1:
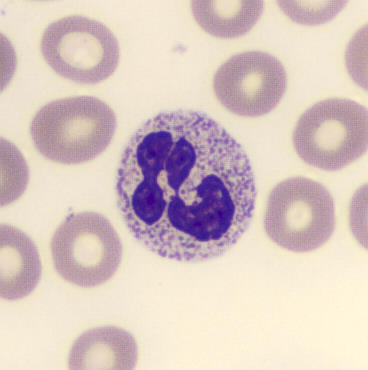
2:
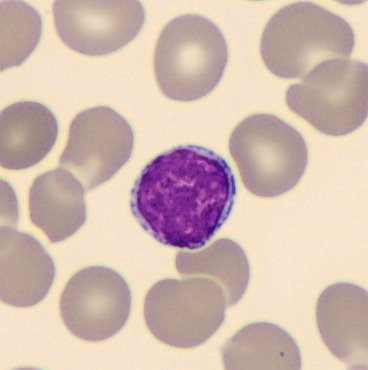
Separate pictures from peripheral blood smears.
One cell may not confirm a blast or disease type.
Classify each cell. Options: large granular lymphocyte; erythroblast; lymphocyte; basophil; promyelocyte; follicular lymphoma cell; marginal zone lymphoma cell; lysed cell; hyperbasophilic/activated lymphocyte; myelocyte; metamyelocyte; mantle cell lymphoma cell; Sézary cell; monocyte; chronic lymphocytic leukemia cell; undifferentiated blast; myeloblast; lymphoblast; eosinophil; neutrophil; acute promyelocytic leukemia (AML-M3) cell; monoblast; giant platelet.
1: neutrophil
2: chronic lymphocytic leukemia cell